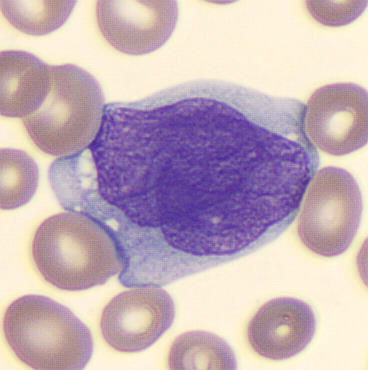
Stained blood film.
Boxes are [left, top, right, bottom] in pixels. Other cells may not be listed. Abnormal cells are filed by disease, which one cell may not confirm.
[50, 77, 322, 290]: monoblast